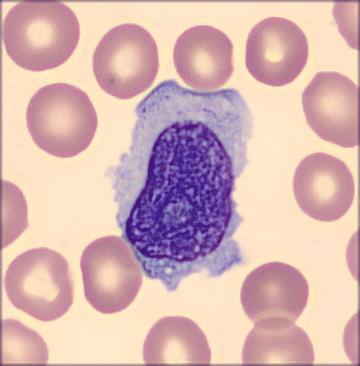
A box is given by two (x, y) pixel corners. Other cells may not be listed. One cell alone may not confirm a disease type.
Stained blood film.
(108, 80)-(252, 290): marginal zone lymphoma cell